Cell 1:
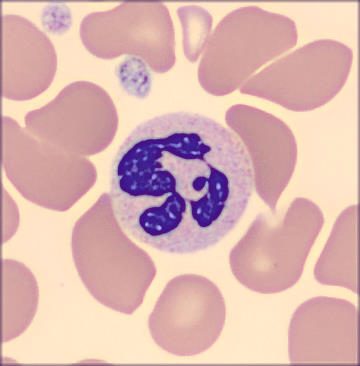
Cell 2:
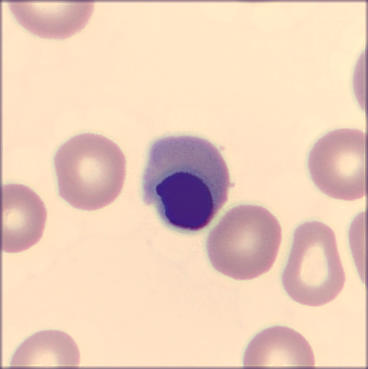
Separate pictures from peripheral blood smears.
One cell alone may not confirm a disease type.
Cell 1: neutrophil
Cell 2: erythroblast